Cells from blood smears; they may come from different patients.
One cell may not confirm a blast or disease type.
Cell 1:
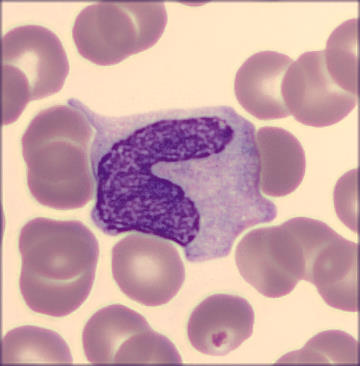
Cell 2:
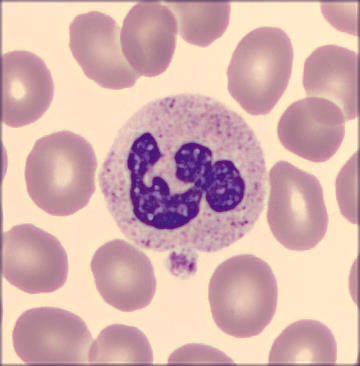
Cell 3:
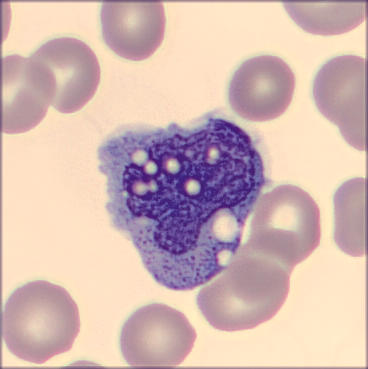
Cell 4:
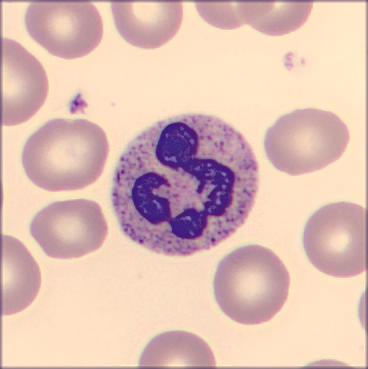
Cell 1: monocyte
Cell 2: neutrophil
Cell 3: monocyte
Cell 4: neutrophil